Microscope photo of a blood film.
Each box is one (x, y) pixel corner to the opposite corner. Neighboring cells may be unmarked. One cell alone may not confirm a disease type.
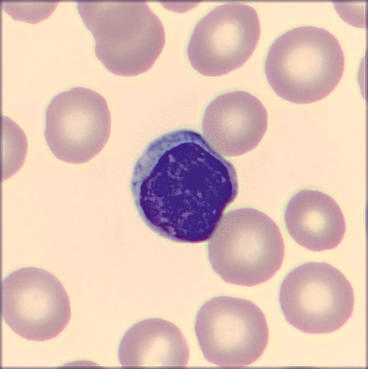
(129, 125) to (237, 243): chronic lymphocytic leukemia cell